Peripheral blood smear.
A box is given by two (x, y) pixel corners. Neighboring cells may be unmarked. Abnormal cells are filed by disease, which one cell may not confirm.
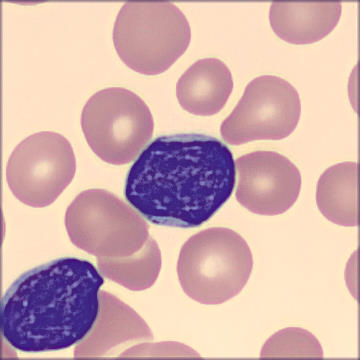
Chronic lymphocytic leukemia cell: (2, 257)-(103, 357)
Chronic lymphocytic leukemia cell: (124, 130)-(236, 229)